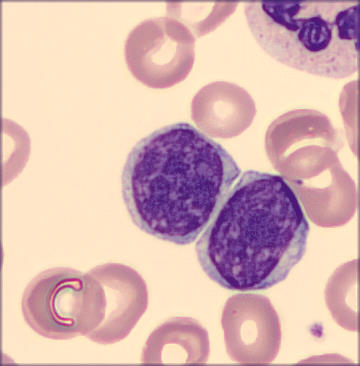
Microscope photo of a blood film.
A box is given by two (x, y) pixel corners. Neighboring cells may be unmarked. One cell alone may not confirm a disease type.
Chronic lymphocytic leukemia cell: (120, 121)-(238, 246)
Chronic lymphocytic leukemia cell: (197, 170)-(310, 292)